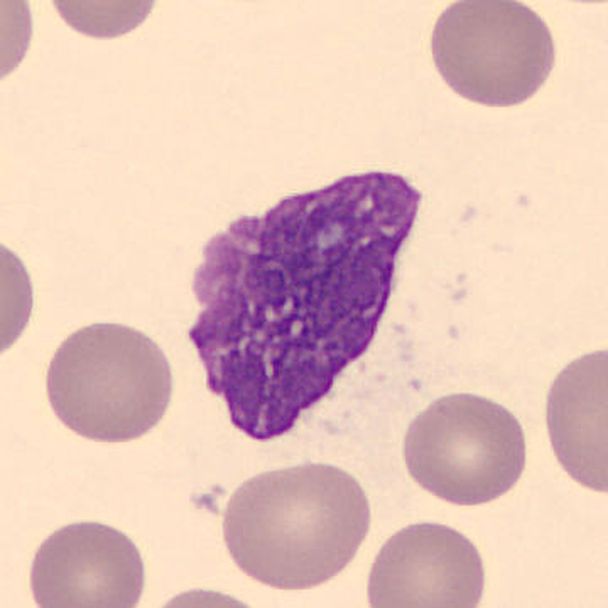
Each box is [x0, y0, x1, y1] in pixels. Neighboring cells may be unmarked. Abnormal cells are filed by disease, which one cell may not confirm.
Blood smear, cell morphology.
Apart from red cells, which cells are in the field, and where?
Lysed cell: [187, 171, 421, 445]